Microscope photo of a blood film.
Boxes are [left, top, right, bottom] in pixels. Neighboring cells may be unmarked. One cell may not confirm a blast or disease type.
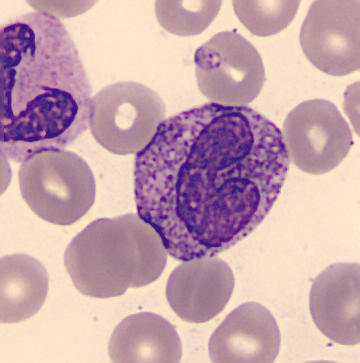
[132, 99, 290, 261]: metamyelocyte